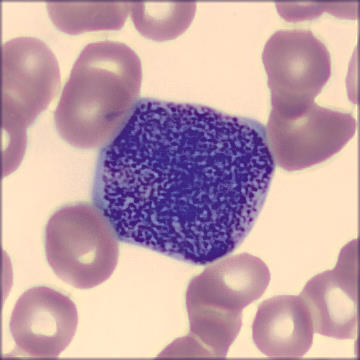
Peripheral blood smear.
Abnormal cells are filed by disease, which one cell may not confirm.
Classified as a promyelocyte.